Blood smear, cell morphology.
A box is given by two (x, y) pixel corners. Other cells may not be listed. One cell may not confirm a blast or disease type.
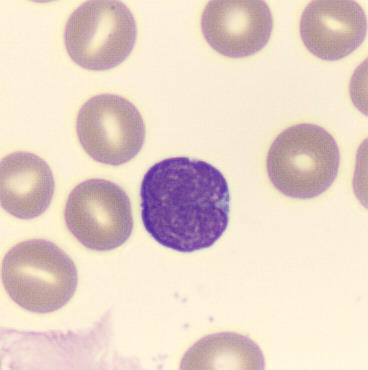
Follicular lymphoma cell: (138, 153)-(233, 254)